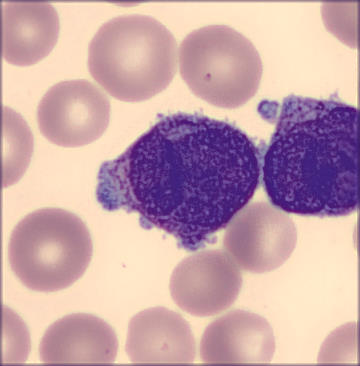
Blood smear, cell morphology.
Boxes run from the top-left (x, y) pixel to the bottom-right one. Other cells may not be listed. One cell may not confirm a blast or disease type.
Acute promyelocytic leukemia (AML-M3) cell: (95, 108) to (260, 249)
Acute promyelocytic leukemia (AML-M3) cell: (261, 93) to (358, 218)